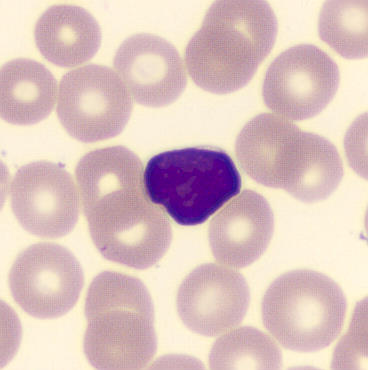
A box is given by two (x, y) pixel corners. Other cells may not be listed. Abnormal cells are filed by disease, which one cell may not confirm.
Microscope photo of a blood film.
Follicular lymphoma cell: (142, 142)-(241, 226)